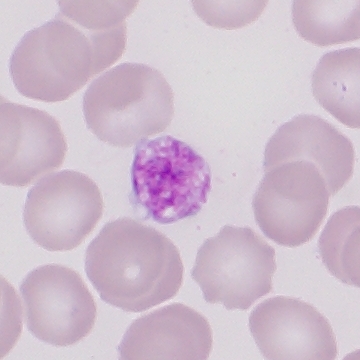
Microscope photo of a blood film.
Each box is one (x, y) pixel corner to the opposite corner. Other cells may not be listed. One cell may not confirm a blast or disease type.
Giant platelet: (127, 132) to (212, 224)